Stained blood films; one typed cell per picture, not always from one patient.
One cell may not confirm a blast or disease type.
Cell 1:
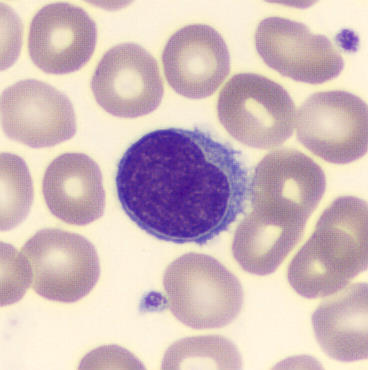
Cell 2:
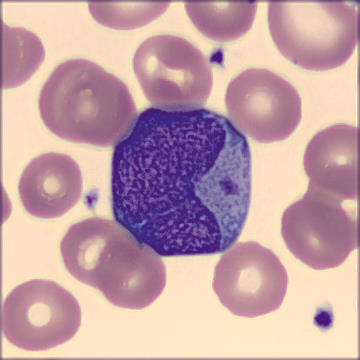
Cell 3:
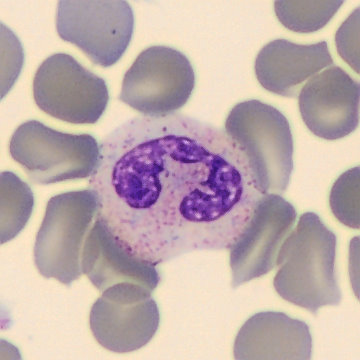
Cell 1: marginal zone lymphoma cell
Cell 2: myeloblast
Cell 3: neutrophil